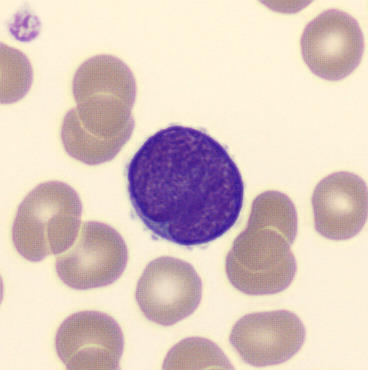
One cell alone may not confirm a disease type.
Stained blood film.
Classified as an undifferentiated blast.